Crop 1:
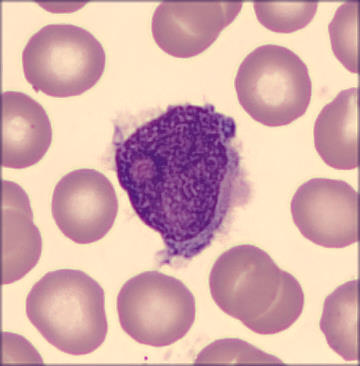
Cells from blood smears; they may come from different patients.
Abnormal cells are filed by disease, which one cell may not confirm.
Mantle cell lymphoma cell.
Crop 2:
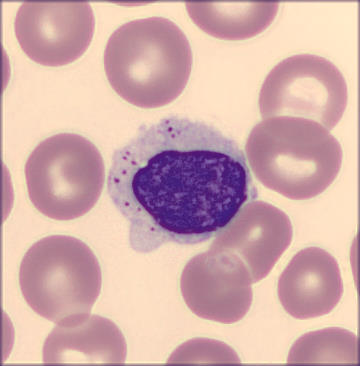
Large granular lymphocyte.
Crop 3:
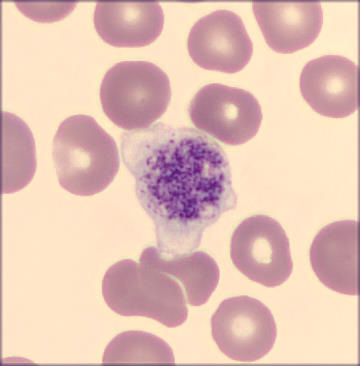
Giant platelet.
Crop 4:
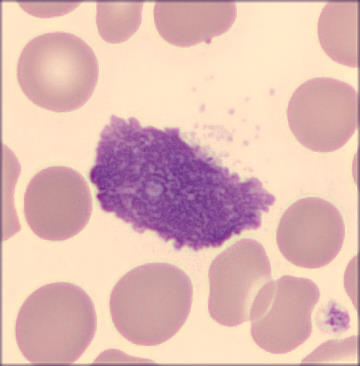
Lysed cell.